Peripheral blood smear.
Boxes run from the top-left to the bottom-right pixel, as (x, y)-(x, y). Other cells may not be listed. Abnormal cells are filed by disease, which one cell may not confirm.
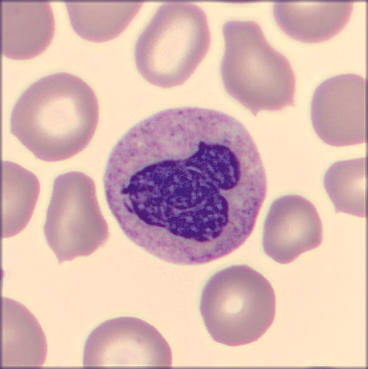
Neutrophil: (102, 106)-(268, 267)